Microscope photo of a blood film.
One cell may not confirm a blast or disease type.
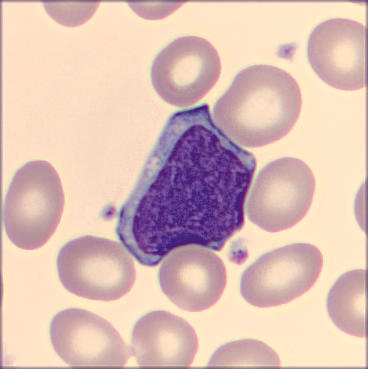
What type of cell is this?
Chronic lymphocytic leukemia cell.